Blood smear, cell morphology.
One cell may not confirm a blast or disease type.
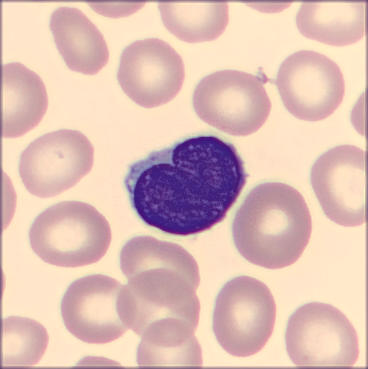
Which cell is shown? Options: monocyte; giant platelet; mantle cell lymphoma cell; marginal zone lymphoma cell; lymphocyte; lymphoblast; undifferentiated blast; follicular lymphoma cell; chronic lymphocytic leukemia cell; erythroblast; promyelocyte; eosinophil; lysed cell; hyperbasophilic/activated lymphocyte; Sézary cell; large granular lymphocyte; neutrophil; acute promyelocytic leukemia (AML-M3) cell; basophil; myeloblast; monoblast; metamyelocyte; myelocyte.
Sézary cell.